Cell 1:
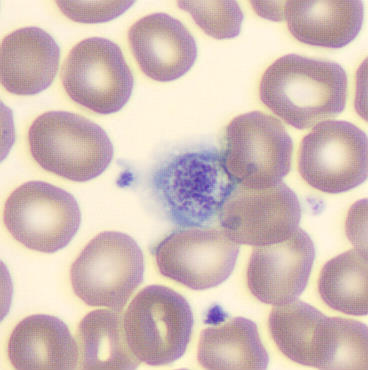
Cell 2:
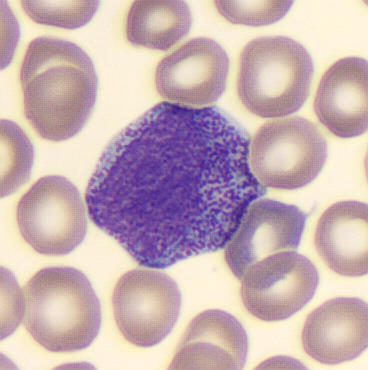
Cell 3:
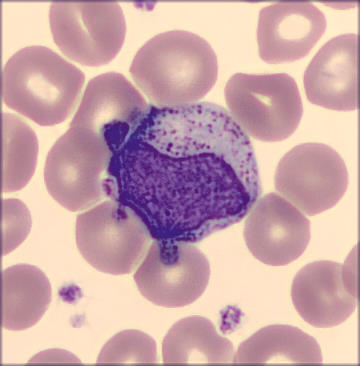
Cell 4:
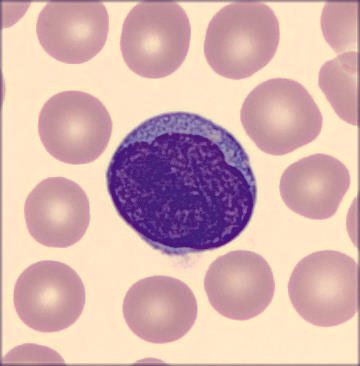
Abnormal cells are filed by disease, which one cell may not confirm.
Separate pictures from peripheral blood smears.
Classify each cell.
Cell 1: giant platelet
Cell 2: promyelocyte
Cell 3: metamyelocyte
Cell 4: Sézary cell